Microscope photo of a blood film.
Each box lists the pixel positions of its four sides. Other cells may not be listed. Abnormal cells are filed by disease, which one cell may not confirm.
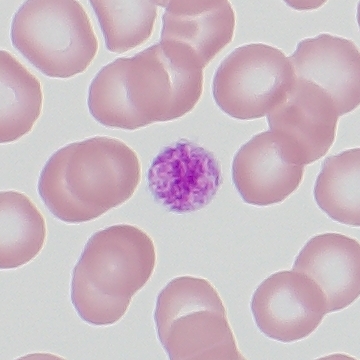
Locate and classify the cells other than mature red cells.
Giant platelet: left=143, top=136, right=226, bottom=215